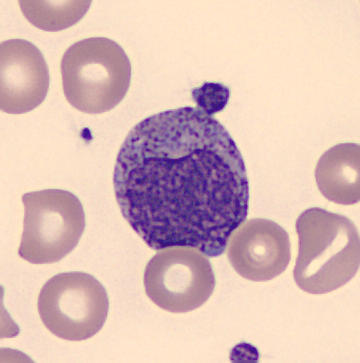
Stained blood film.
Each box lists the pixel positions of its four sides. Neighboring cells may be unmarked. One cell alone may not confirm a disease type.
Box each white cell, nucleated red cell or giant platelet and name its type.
Myelocyte: left=111, top=107, right=251, bottom=259